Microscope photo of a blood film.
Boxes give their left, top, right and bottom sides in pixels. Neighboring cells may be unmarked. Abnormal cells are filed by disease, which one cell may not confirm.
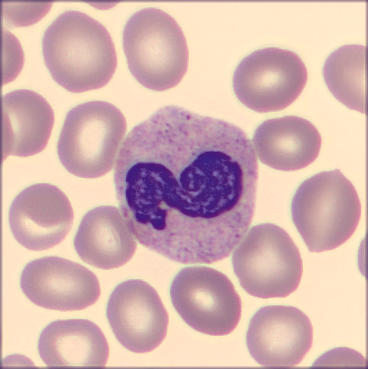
left=114, top=106, right=259, bottom=266: neutrophil